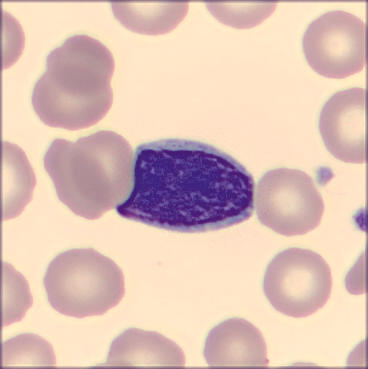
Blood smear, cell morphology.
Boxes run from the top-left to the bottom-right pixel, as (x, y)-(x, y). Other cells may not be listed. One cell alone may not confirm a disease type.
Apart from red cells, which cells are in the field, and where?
Chronic lymphocytic leukemia cell: (116, 134)-(256, 236)